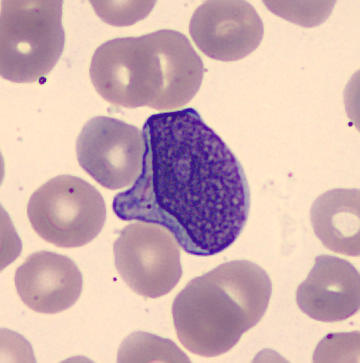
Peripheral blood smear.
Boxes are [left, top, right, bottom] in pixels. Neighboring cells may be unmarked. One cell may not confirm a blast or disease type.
[108, 106, 214, 258]: undifferentiated blast